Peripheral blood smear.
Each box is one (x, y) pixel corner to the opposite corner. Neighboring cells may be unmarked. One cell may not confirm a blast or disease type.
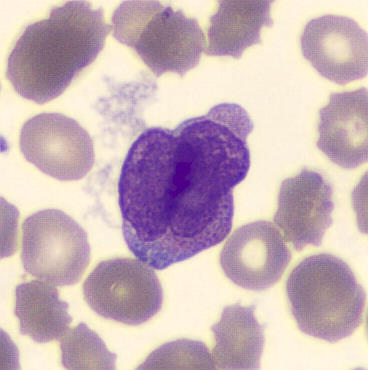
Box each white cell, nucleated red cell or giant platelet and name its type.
Acute promyelocytic leukemia (AML-M3) cell: (113, 108) to (253, 273)